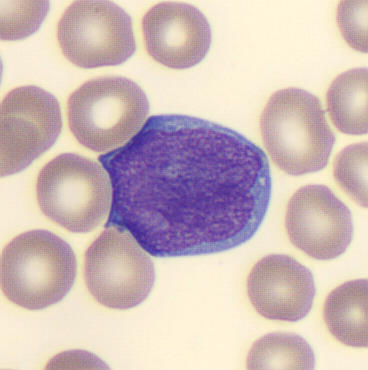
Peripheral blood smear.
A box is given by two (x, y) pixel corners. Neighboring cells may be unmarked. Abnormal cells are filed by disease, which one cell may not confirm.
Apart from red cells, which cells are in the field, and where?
Undifferentiated blast: (98, 107)-(277, 259)